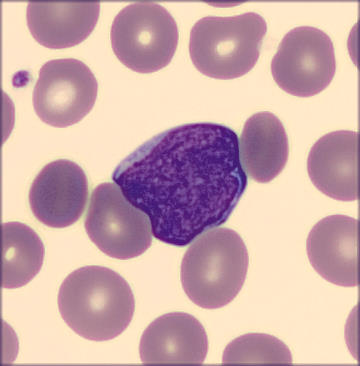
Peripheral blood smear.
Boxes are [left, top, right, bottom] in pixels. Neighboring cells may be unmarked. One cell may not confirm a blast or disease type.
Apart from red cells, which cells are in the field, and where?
Follicular lymphoma cell: [110, 121, 248, 245]